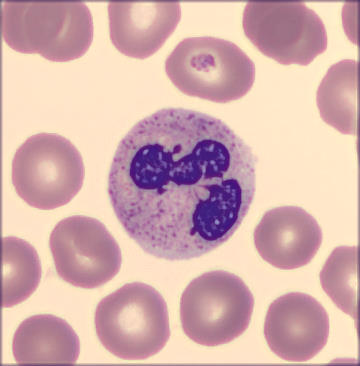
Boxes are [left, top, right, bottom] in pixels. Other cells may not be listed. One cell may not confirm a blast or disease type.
Blood smear, cell morphology.
[106, 106, 257, 262]: neutrophil